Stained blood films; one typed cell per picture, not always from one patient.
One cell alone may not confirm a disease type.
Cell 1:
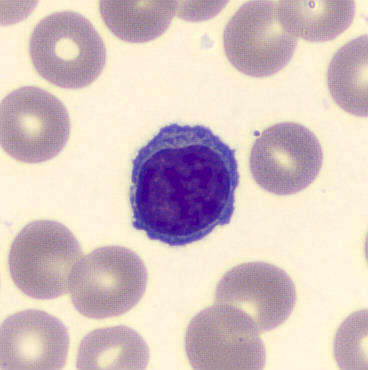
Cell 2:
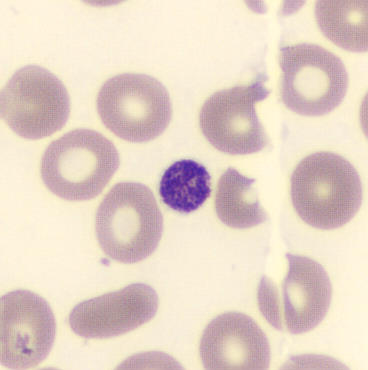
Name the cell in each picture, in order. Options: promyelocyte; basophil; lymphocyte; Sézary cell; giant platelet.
Cell 1: lymphocyte
Cell 2: giant platelet